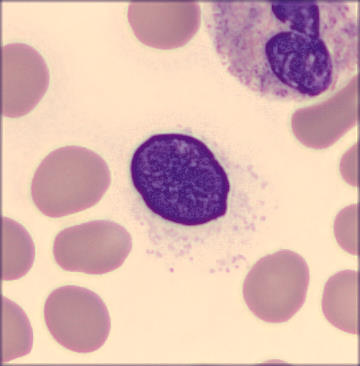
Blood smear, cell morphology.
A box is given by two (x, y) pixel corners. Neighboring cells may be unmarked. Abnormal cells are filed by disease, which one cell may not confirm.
Lysed cell: (128, 130)-(231, 229)